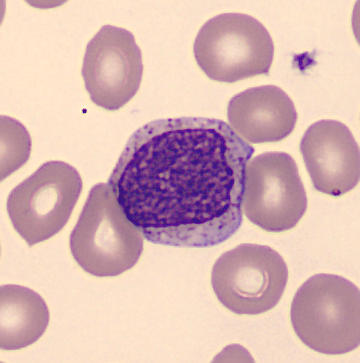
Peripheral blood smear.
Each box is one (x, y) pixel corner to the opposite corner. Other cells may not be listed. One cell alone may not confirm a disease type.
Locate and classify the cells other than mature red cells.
Myelocyte: (106, 112) to (252, 248)